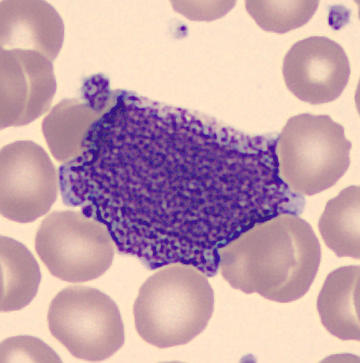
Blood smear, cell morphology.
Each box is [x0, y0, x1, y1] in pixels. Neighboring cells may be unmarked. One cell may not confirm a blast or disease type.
Promyelocyte: [59, 87, 297, 281]